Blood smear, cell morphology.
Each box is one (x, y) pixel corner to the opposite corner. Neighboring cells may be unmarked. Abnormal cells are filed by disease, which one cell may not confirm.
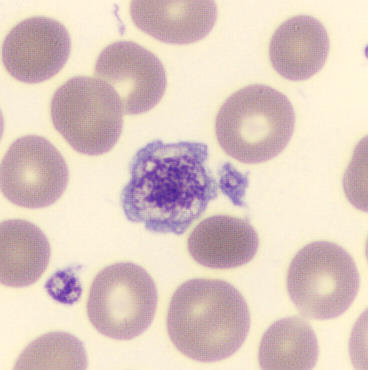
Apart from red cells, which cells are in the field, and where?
Giant platelet: (121, 136) to (215, 237)